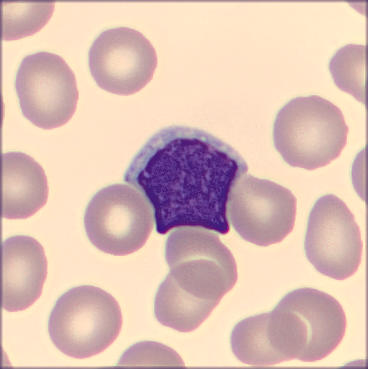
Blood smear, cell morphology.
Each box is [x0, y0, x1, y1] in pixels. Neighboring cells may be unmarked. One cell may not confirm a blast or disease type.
[124, 123, 246, 239]: chronic lymphocytic leukemia cell